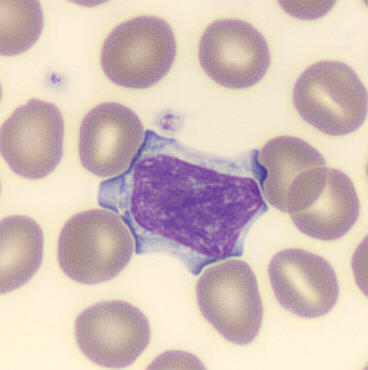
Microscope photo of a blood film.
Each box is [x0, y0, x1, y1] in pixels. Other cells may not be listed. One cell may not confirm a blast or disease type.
[96, 126, 267, 277]: hyperbasophilic/activated lymphocyte